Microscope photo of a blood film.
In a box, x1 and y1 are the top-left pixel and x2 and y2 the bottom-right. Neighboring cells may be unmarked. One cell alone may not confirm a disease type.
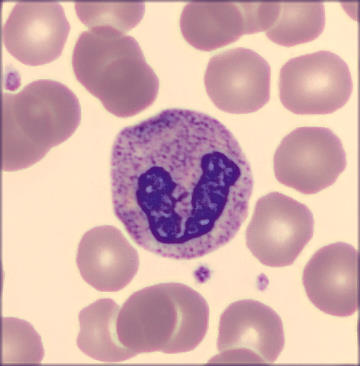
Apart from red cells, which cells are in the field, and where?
Neutrophil: x1=108 y1=106 x2=254 y2=262